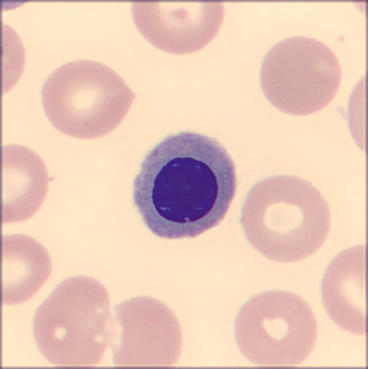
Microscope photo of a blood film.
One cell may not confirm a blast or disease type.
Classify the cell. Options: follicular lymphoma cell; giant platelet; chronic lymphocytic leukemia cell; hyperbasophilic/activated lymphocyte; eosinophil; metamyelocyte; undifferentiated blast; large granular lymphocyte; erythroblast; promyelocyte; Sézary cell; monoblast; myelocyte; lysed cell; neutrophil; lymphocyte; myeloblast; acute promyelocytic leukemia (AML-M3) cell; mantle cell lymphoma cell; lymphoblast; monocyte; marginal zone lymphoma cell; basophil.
This is an erythroblast.